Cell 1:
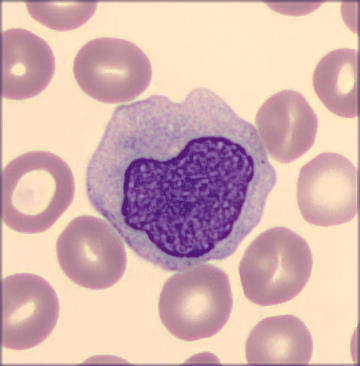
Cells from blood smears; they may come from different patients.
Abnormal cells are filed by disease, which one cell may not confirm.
Monocyte.
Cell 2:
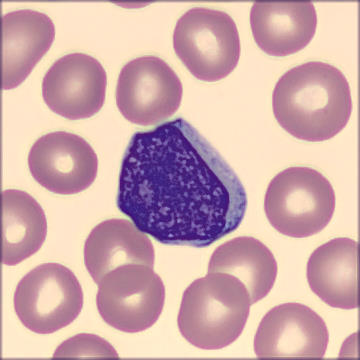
Chronic lymphocytic leukemia cell.
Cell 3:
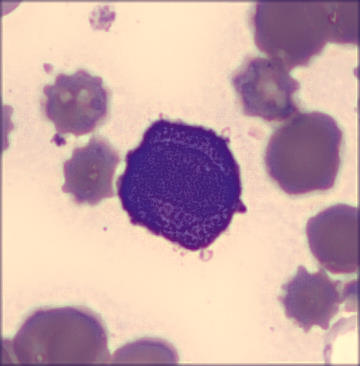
Acute promyelocytic leukemia (AML-M3) cell.
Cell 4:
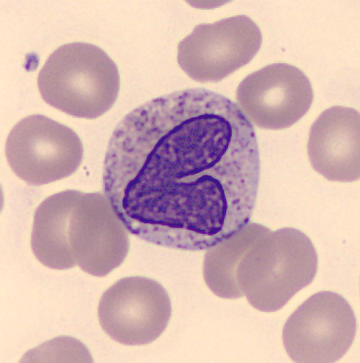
Metamyelocyte.
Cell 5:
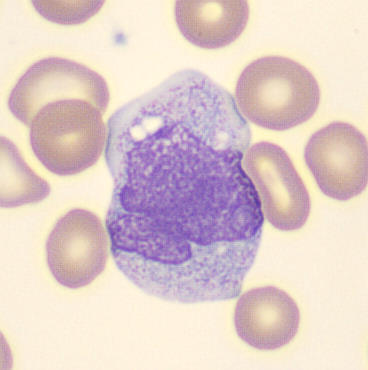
Monocyte.
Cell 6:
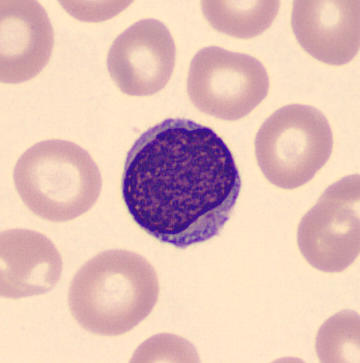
Marginal zone lymphoma cell.